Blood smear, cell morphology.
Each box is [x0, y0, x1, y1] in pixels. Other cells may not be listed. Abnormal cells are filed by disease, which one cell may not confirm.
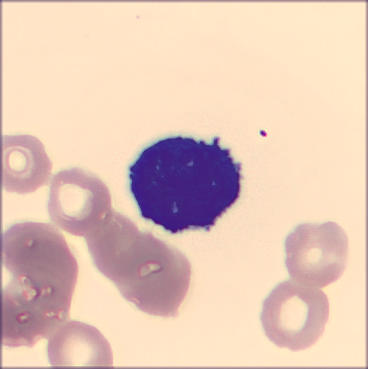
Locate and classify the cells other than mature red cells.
Lymphocyte: [122, 132, 238, 234]